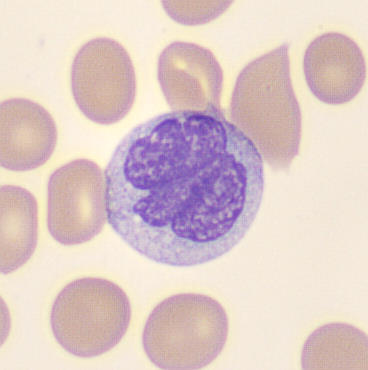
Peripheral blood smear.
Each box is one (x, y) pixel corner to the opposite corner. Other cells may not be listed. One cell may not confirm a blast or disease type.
Monocyte: (97, 102) to (267, 272)